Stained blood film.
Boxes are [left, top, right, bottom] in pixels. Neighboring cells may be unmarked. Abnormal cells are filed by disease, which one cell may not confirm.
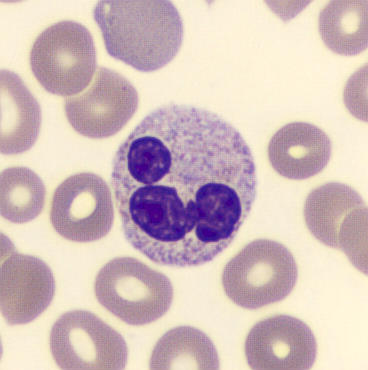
Neutrophil: [110, 102, 259, 270]